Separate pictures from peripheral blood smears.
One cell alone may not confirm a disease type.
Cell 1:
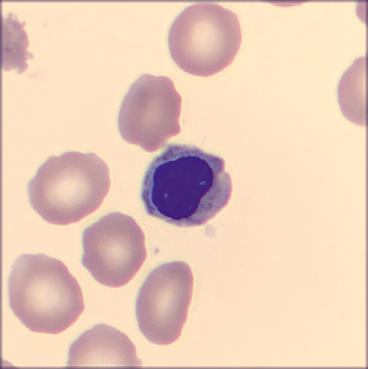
Erythroblast.
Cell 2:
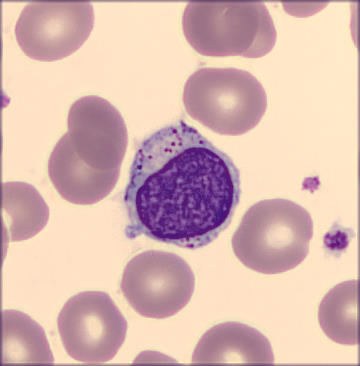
Large granular lymphocyte.